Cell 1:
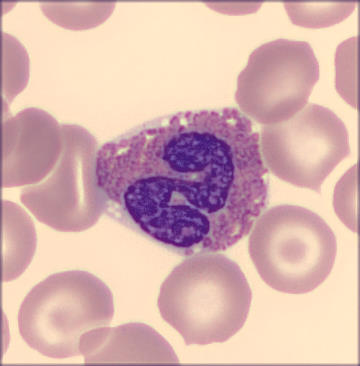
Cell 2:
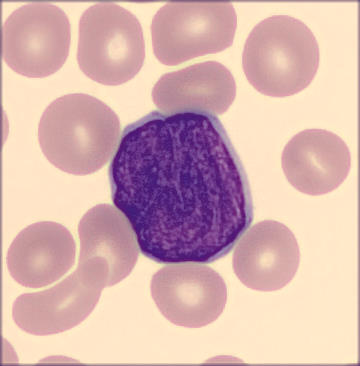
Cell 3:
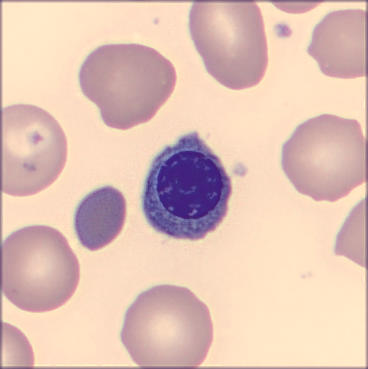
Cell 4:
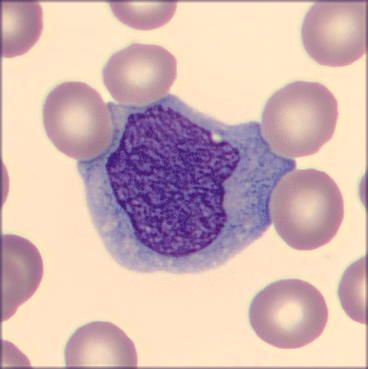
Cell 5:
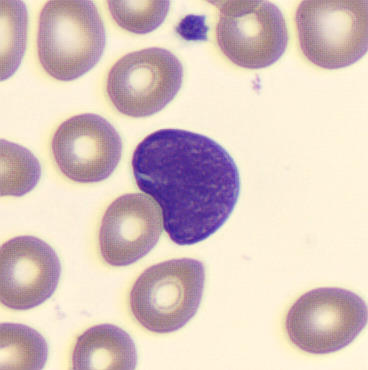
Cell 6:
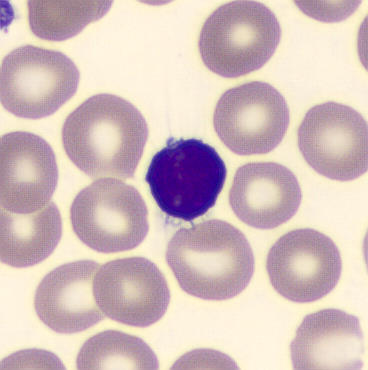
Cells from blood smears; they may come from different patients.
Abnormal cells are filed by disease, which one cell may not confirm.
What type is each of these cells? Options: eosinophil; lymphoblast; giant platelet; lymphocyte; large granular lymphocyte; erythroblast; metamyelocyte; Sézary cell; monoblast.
Cell 1: eosinophil
Cell 2: Sézary cell
Cell 3: erythroblast
Cell 4: monoblast
Cell 5: lymphoblast
Cell 6: lymphocyte